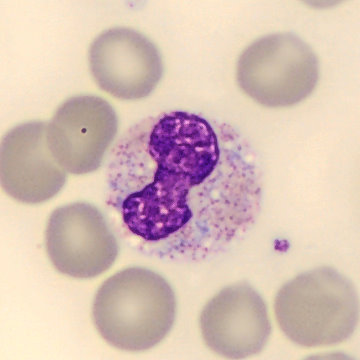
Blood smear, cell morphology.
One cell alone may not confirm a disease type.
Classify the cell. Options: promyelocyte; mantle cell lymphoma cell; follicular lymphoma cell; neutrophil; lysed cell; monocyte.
Neutrophil.